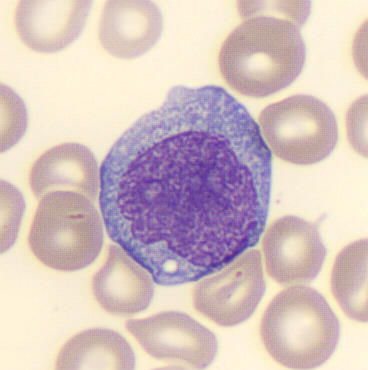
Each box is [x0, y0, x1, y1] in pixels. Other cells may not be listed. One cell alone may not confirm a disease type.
Microscope photo of a blood film.
Monoblast: [94, 78, 277, 287]